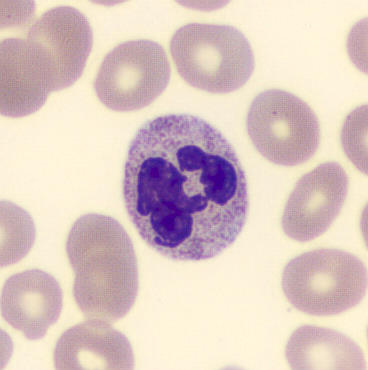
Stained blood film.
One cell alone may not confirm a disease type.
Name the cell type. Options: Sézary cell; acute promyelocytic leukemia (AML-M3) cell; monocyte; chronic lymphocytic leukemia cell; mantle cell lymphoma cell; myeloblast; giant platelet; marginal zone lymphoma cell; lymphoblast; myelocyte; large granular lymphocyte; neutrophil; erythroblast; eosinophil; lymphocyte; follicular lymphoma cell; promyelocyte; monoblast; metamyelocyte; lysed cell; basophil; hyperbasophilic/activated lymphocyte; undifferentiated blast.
This is a neutrophil.